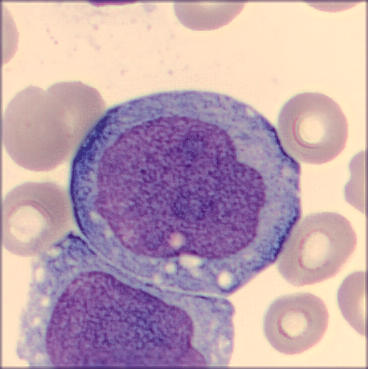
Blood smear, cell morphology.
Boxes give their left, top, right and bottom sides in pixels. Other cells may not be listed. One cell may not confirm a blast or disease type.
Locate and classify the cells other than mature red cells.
Monoblast: left=13, top=254, right=233, bottom=369
Monoblast: left=61, top=86, right=305, bottom=299